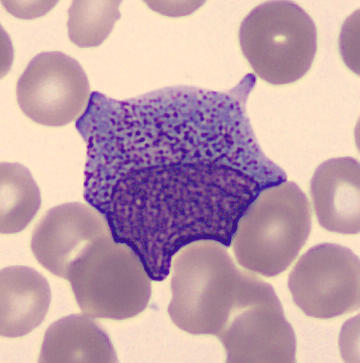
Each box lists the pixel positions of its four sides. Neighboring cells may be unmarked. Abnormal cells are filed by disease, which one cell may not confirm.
Peripheral blood smear.
Promyelocyte: left=77, top=78, right=285, bottom=279